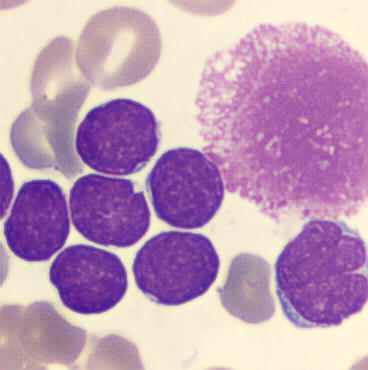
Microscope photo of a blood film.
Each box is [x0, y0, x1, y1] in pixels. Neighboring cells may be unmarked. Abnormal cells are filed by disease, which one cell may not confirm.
7 cells are marked: follicular lymphoma cell (6) and lysed cell (1).
Follicular lymphoma cell: [4, 148, 74, 262]
Follicular lymphoma cell: [20, 233, 127, 323]
Follicular lymphoma cell: [61, 78, 165, 165]
Follicular lymphoma cell: [117, 214, 245, 311]
Follicular lymphoma cell: [144, 148, 226, 221]
Lysed cell: [196, 21, 368, 212]
Follicular lymphoma cell: [260, 216, 368, 315]